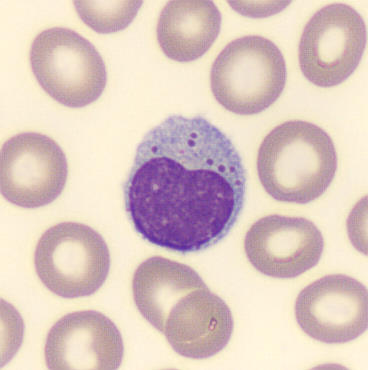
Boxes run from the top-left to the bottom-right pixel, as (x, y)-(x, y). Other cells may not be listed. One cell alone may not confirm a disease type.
Stained blood film.
(121, 112)-(250, 254): large granular lymphocyte